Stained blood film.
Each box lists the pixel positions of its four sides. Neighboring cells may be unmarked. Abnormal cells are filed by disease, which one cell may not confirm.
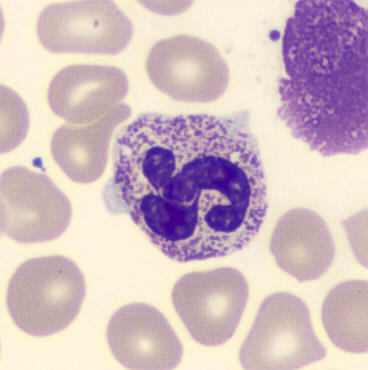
Neutrophil: left=103, top=107, right=273, bottom=265
Lysed cell: left=254, top=4, right=368, bottom=161